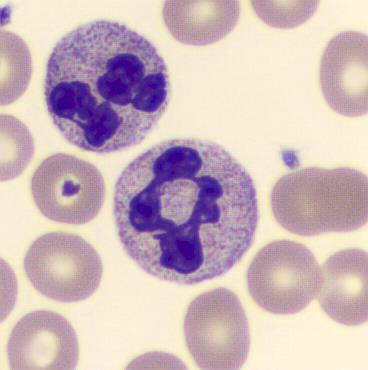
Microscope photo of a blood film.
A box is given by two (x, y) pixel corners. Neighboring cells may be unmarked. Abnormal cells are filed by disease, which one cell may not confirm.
Neutrophil: (41, 16)-(172, 156)
Neutrophil: (110, 136)-(259, 288)